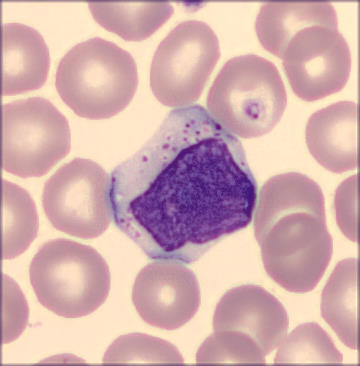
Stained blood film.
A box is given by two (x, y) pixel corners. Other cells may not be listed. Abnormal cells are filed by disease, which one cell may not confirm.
(108, 107)-(257, 264): large granular lymphocyte